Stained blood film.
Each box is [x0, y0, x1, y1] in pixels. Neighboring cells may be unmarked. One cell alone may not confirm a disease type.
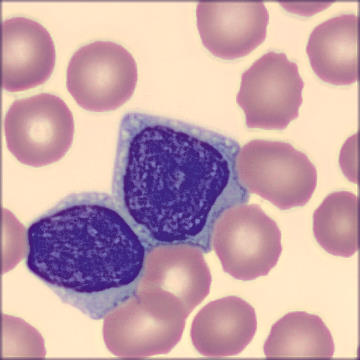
Chronic lymphocytic leukemia cell: [23, 188, 147, 320]
Chronic lymphocytic leukemia cell: [111, 108, 248, 254]